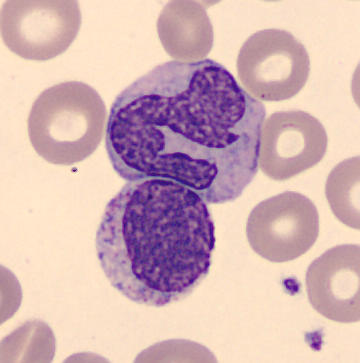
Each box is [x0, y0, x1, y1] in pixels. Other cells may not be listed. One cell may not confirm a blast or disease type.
Blood smear, cell morphology.
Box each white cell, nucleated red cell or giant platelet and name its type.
Monocyte: [69, 53, 258, 190]
Myelocyte: [95, 176, 215, 308]